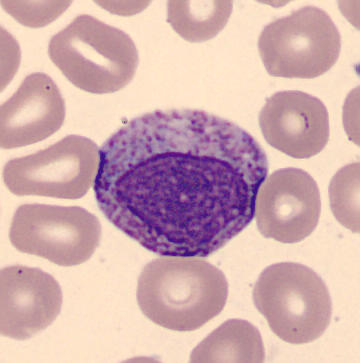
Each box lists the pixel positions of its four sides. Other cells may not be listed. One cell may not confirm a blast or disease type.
Blood smear, cell morphology.
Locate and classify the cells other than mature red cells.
Promyelocyte: left=92, top=102, right=265, bottom=259